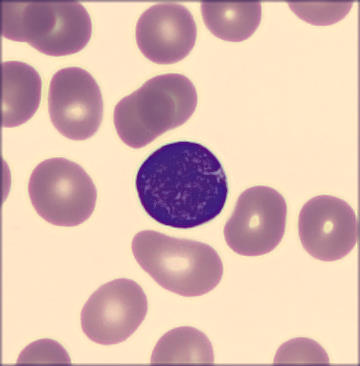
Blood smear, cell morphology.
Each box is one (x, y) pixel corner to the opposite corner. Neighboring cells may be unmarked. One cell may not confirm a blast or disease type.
Follicular lymphoma cell: (133, 138) to (230, 230)